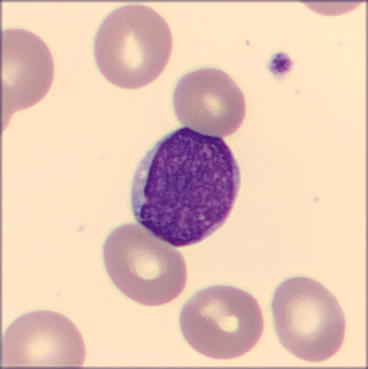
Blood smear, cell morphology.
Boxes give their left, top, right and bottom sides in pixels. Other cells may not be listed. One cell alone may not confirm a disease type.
left=129, top=125, right=241, bottom=247: lymphoblast